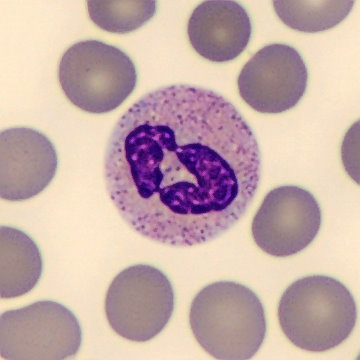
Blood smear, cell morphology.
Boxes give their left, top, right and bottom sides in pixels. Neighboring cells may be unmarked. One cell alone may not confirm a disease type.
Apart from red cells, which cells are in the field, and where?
Neutrophil: left=101, top=81, right=263, bottom=250